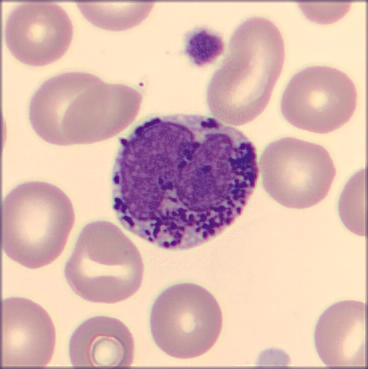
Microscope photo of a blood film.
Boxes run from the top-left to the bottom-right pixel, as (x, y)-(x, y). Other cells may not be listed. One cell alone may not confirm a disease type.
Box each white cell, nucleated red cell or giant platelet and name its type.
Basophil: (108, 110)-(258, 250)